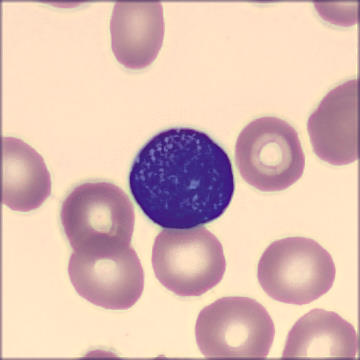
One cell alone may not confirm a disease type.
Blood smear, cell morphology.
Undifferentiated blast.